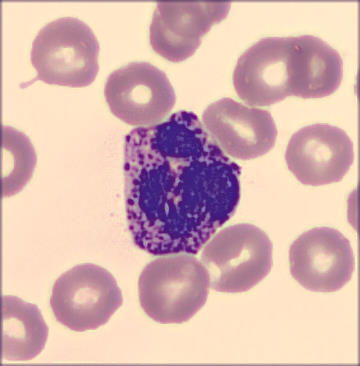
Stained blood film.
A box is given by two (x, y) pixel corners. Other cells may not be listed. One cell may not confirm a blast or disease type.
Basophil: (121, 109)-(242, 257)